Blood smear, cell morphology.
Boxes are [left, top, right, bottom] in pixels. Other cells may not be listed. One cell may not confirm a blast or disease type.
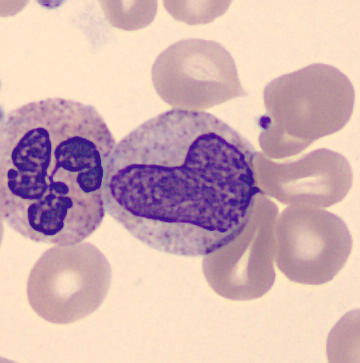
Metamyelocyte: [103, 108, 259, 257]